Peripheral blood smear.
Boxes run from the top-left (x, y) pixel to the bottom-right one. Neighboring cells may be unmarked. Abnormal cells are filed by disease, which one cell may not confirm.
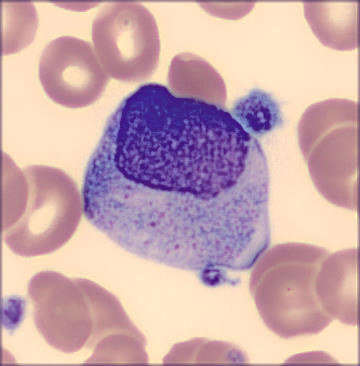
Monocyte: (81, 82) to (267, 278)